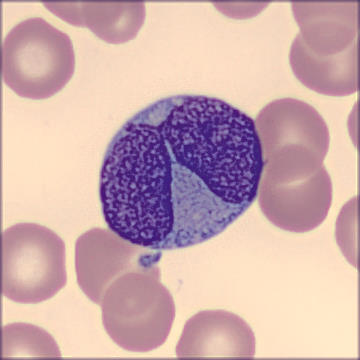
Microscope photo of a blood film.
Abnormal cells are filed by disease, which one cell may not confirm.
Classified as a myeloblast.